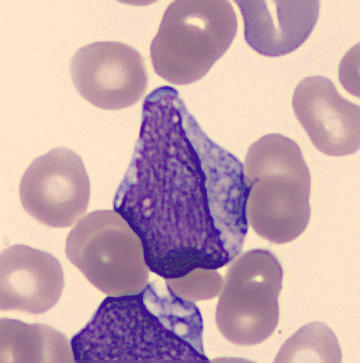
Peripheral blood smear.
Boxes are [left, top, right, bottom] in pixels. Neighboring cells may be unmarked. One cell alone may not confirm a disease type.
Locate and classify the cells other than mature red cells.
Myeloblast: [78, 297, 220, 363]
Myeloblast: [111, 82, 250, 295]